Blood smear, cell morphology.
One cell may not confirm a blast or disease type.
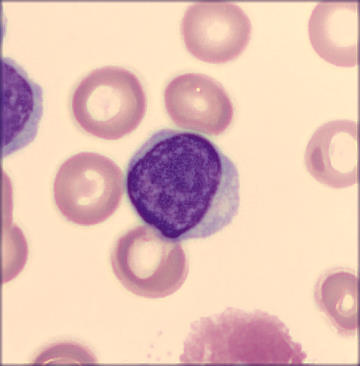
This is a chronic lymphocytic leukemia cell.